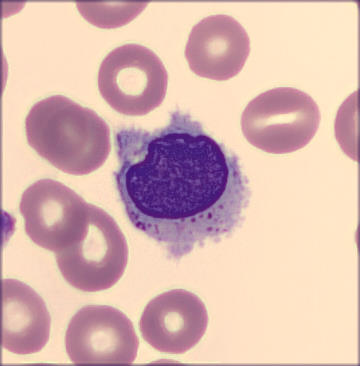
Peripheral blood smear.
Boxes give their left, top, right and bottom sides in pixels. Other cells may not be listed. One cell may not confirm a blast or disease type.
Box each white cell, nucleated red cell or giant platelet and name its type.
Large granular lymphocyte: left=113, top=111, right=250, bottom=258